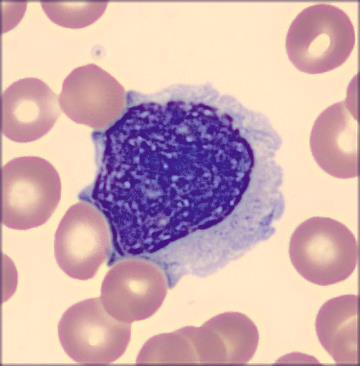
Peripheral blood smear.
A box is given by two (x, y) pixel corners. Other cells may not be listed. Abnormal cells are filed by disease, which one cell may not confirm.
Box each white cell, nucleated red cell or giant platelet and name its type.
Marginal zone lymphoma cell: (85, 76)-(284, 284)